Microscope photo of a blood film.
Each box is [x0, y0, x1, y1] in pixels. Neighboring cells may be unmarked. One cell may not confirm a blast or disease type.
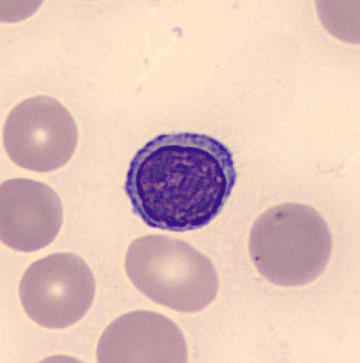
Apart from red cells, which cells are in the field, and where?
Chronic lymphocytic leukemia cell: [124, 130, 237, 232]